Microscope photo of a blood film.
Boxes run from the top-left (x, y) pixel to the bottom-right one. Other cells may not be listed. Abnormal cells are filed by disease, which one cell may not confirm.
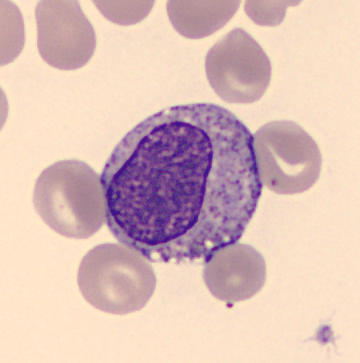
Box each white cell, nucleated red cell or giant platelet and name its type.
Myelocyte: (97, 102) to (263, 265)